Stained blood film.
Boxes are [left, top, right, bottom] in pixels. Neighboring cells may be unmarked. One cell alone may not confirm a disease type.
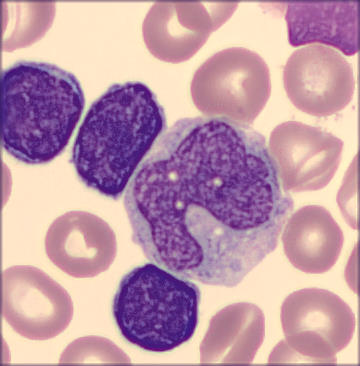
[0, 60, 84, 165]: chronic lymphocytic leukemia cell
[70, 79, 166, 200]: chronic lymphocytic leukemia cell
[111, 262, 201, 352]: chronic lymphocytic leukemia cell
[144, 126, 284, 278]: monocyte
4 cells are marked: chronic lymphocytic leukemia cell (3) and monocyte (1).